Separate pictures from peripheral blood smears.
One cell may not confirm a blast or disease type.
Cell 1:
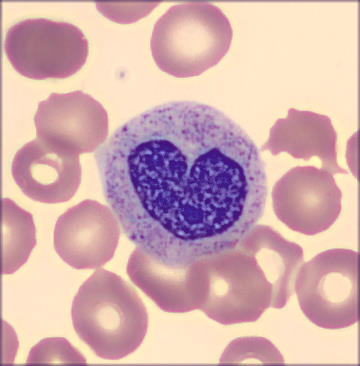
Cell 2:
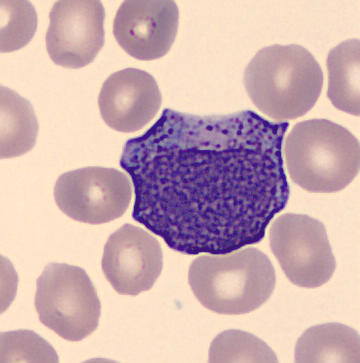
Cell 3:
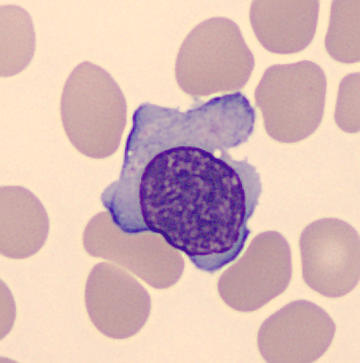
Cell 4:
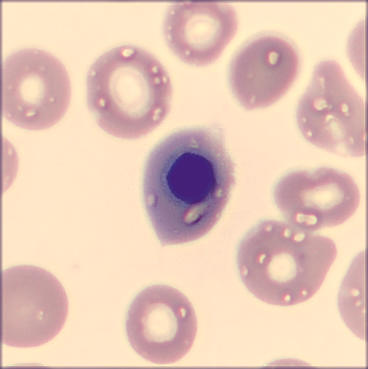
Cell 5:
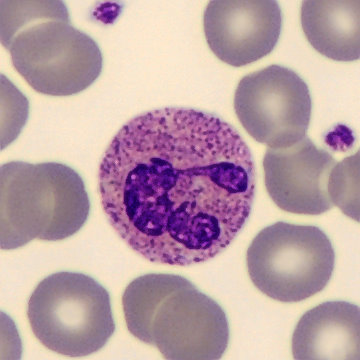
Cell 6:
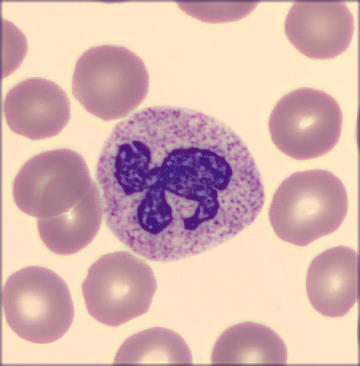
Cell 1: metamyelocyte
Cell 2: promyelocyte
Cell 3: hyperbasophilic/activated lymphocyte
Cell 4: erythroblast
Cell 5: neutrophil
Cell 6: neutrophil